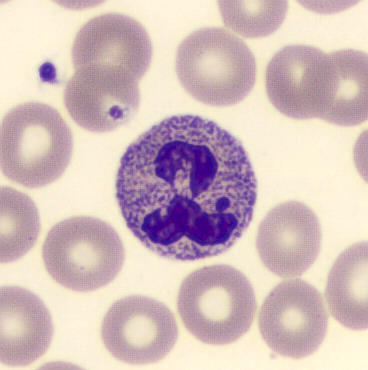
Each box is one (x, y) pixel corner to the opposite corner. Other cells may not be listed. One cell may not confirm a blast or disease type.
Peripheral blood smear.
Neutrophil: (113, 112) to (260, 265)